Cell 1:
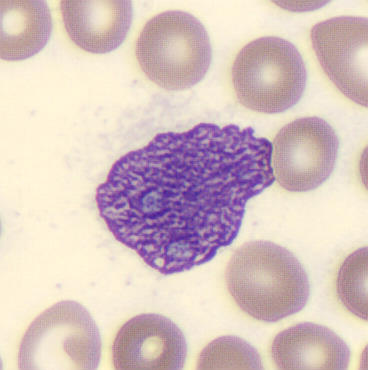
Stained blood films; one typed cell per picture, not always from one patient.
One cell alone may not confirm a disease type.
Lysed cell.
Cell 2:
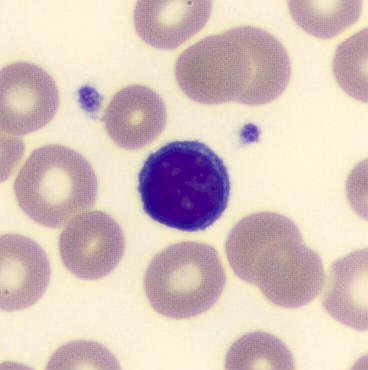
Lymphocyte.
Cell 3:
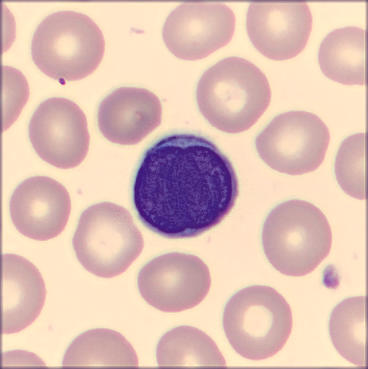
Sézary cell.